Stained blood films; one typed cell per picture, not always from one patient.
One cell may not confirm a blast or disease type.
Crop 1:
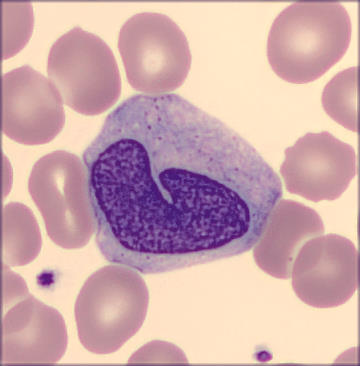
Monocyte.
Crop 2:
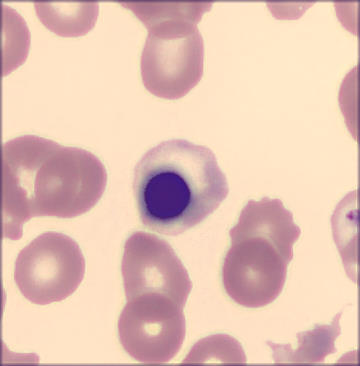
Erythroblast.
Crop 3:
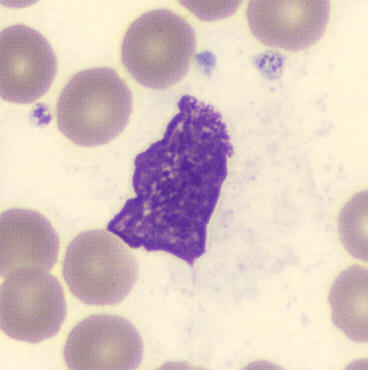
Lysed cell.
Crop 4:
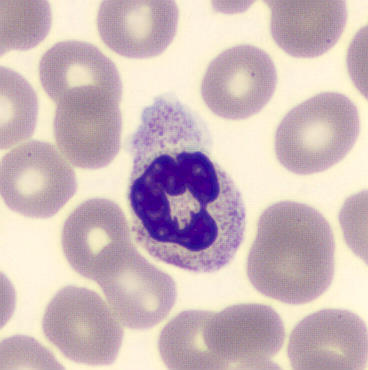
Neutrophil.
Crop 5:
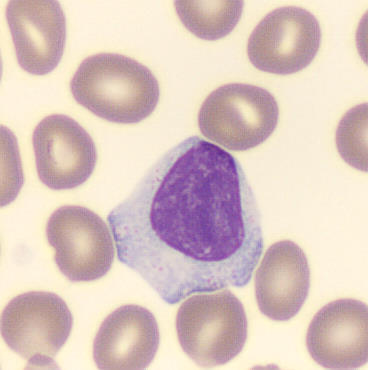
Hyperbasophilic/activated lymphocyte.
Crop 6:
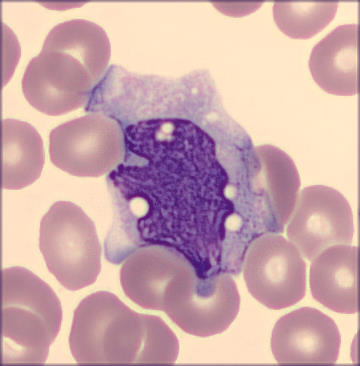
Monocyte.